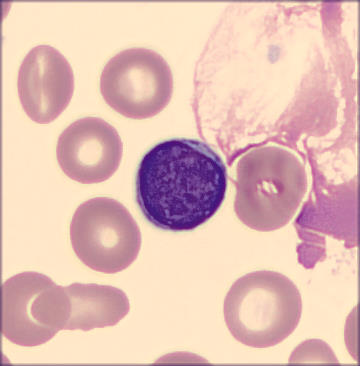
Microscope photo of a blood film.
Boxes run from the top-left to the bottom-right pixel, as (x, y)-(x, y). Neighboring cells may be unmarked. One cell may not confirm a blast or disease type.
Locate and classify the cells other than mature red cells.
Chronic lymphocytic leukemia cell: (133, 135)-(228, 234)